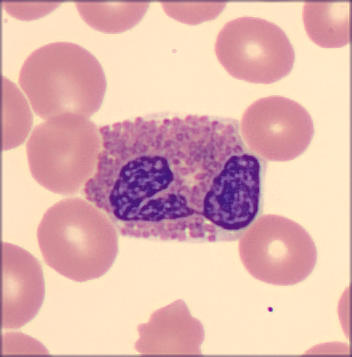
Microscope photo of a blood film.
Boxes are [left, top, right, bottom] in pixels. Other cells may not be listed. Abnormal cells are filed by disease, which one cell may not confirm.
Eosinophil: [83, 107, 264, 244]